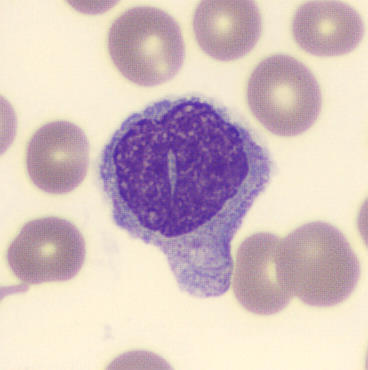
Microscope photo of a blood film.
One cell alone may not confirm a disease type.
Monocyte.